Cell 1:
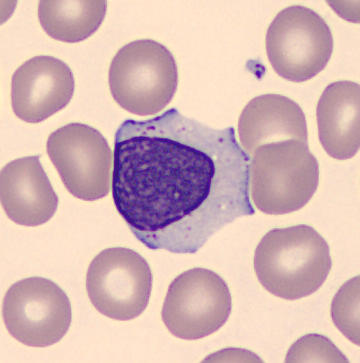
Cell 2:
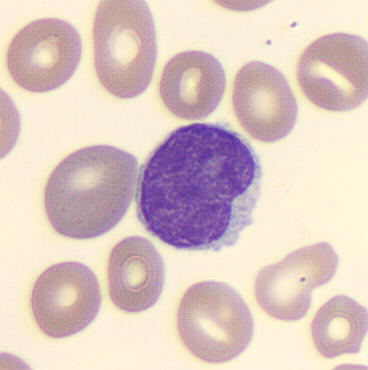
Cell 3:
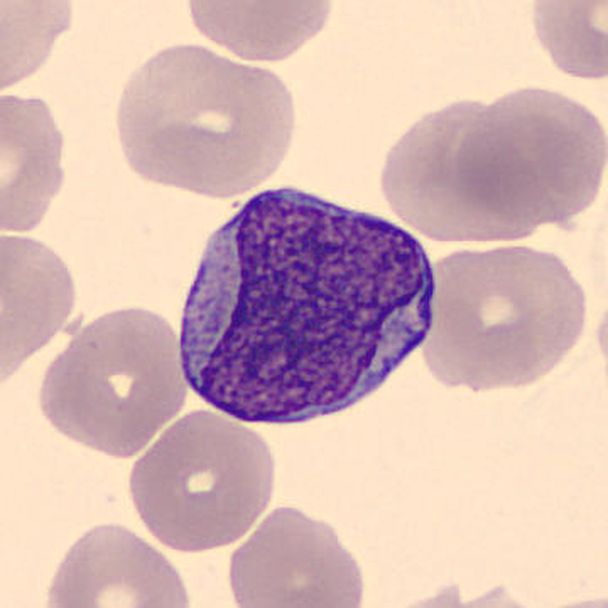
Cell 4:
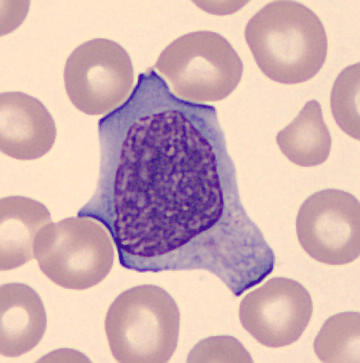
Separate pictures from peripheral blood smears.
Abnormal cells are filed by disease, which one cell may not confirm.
Cell 1: large granular lymphocyte
Cell 2: mantle cell lymphoma cell
Cell 3: myeloblast
Cell 4: hyperbasophilic/activated lymphocyte